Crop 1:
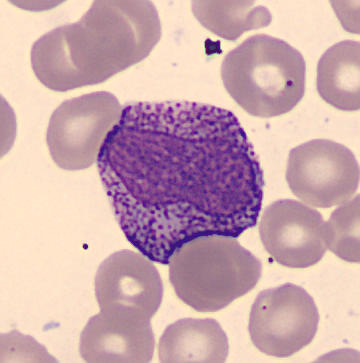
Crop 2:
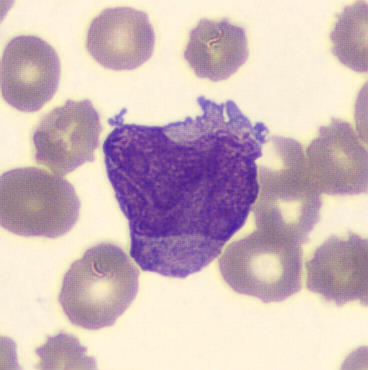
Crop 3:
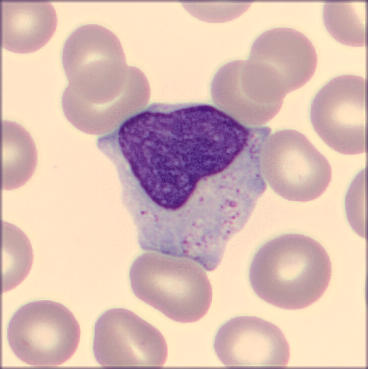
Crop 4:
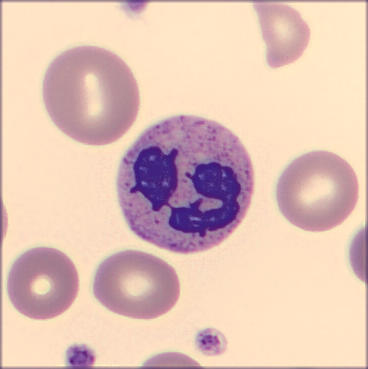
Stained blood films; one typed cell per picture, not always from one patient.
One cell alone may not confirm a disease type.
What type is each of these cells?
Crop 1: promyelocyte
Crop 2: acute promyelocytic leukemia (AML-M3) cell
Crop 3: large granular lymphocyte
Crop 4: neutrophil